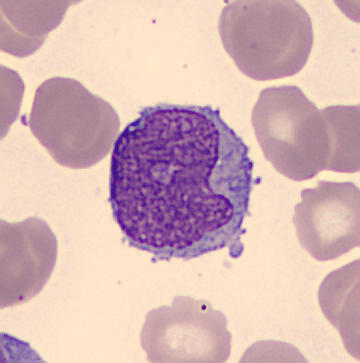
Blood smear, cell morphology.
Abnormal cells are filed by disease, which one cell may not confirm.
Mantle cell lymphoma cell.